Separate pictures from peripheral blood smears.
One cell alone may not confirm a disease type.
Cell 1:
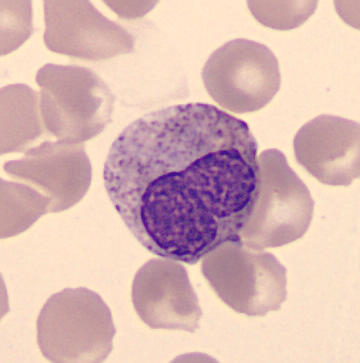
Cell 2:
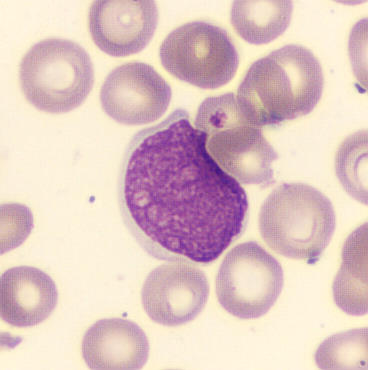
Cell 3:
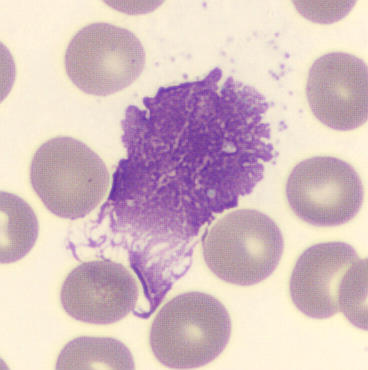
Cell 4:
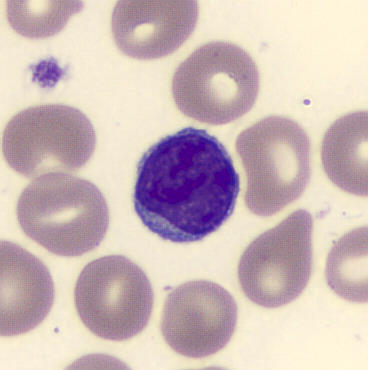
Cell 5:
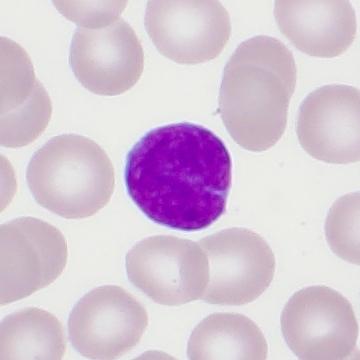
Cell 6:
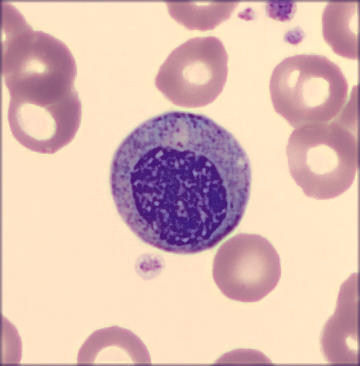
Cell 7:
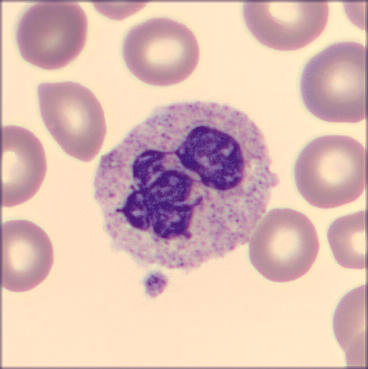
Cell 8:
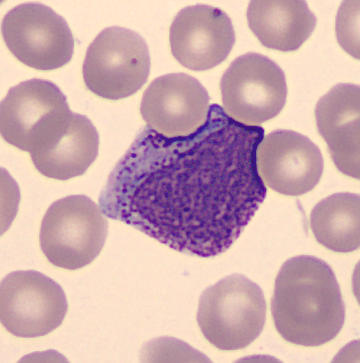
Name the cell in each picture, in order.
Cell 1: metamyelocyte
Cell 2: lymphoblast
Cell 3: lysed cell
Cell 4: lymphocyte
Cell 5: follicular lymphoma cell
Cell 6: myelocyte
Cell 7: neutrophil
Cell 8: large granular lymphocyte